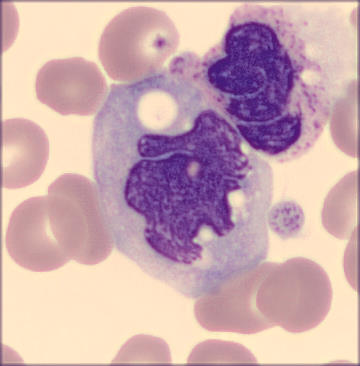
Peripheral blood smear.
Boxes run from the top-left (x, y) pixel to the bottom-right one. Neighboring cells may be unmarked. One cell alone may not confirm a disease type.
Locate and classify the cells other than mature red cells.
Monocyte: (90, 52) to (271, 300)
Neutrophil: (186, 9) to (335, 181)